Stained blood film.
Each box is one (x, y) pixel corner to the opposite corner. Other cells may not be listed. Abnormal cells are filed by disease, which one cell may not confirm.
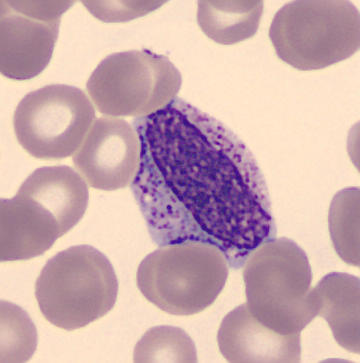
(128, 97) to (274, 269): myelocyte